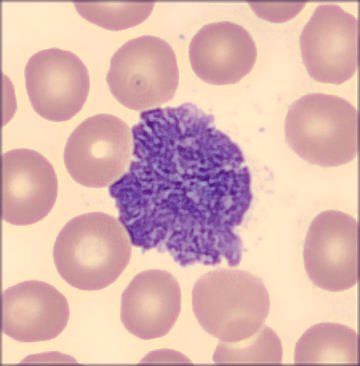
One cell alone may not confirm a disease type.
Peripheral blood smear.
This is a lysed cell.